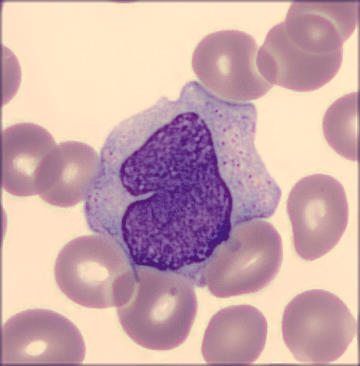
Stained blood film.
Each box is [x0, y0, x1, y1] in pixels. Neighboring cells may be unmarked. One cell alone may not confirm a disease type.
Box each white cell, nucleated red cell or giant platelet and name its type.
Monocyte: [85, 83, 276, 290]